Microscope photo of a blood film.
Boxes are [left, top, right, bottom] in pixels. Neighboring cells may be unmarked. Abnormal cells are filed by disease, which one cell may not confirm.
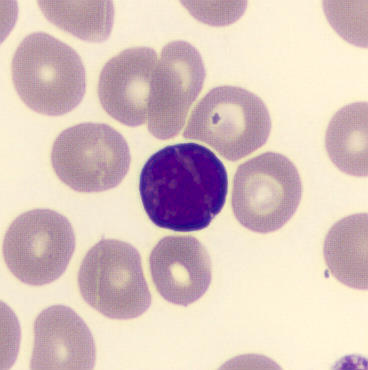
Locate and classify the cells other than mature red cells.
Follicular lymphoma cell: [136, 140, 229, 234]
Follicular lymphoma cell: [321, 351, 367, 369]